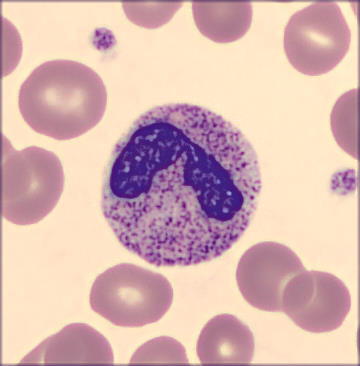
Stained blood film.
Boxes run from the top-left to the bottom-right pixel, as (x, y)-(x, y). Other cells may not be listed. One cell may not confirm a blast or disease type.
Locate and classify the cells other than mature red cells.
Neutrophil: (99, 101)-(261, 268)